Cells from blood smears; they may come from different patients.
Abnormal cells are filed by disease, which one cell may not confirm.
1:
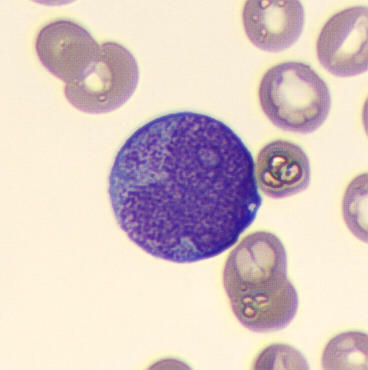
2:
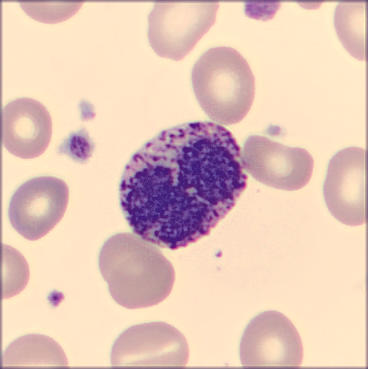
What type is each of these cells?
1: acute promyelocytic leukemia (AML-M3) cell
2: basophil